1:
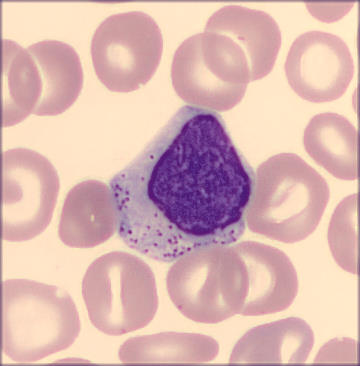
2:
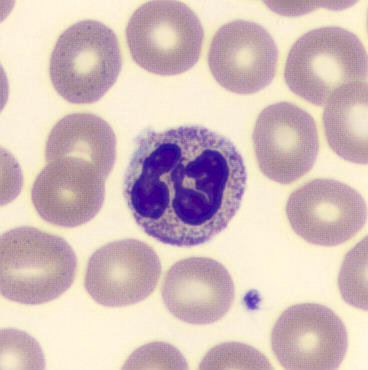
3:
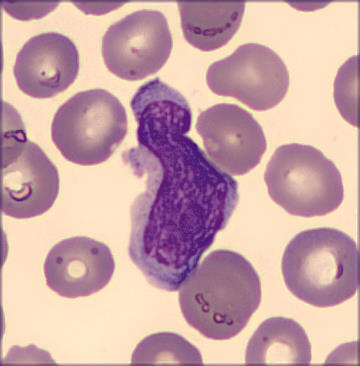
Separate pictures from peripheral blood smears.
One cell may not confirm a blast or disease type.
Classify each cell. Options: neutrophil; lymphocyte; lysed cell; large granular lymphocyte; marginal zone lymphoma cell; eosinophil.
1: large granular lymphocyte
2: neutrophil
3: lymphocyte